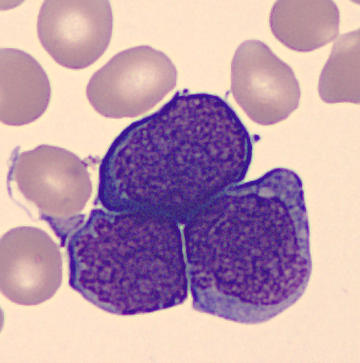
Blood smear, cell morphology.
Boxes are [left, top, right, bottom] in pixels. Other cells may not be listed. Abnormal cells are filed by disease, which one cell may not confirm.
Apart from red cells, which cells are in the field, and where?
Myeloblast: [59, 216, 201, 318]
Myeloblast: [110, 74, 324, 308]
Myeloblast: [184, 168, 313, 324]
3 cells are marked: myeloblast (3).